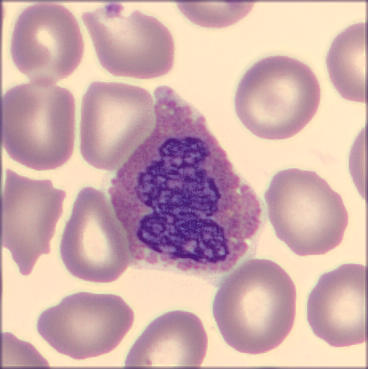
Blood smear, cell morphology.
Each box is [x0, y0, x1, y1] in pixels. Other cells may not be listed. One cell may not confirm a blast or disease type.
[108, 85, 257, 279]: eosinophil